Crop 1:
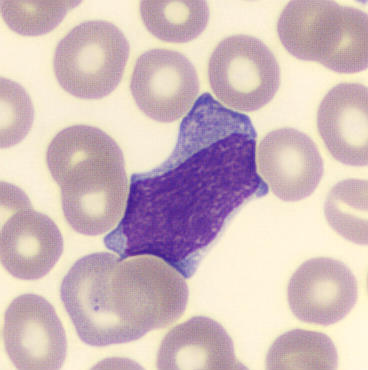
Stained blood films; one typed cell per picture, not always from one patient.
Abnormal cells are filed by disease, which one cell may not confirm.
Hyperbasophilic/activated lymphocyte.
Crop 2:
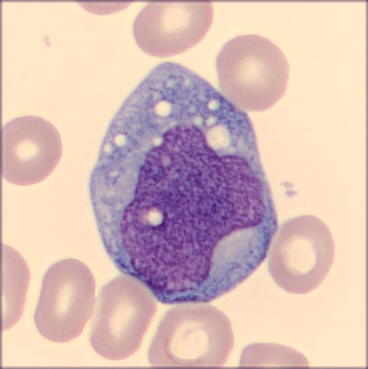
Monoblast.
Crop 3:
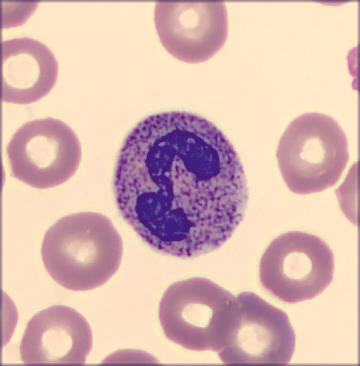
Neutrophil.
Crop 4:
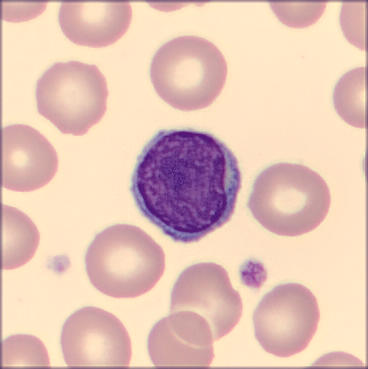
Lymphocyte.